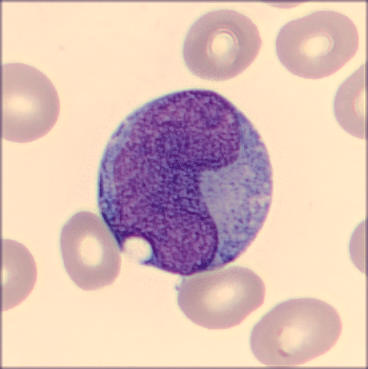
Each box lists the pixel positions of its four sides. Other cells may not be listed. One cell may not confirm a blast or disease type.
Stained blood film.
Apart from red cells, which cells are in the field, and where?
Monoblast: left=93, top=86, right=275, bottom=278